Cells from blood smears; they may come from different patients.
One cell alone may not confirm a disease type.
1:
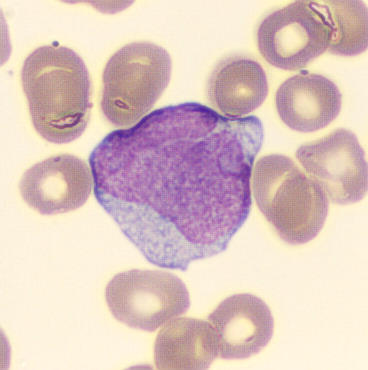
Acute promyelocytic leukemia (AML-M3) cell.
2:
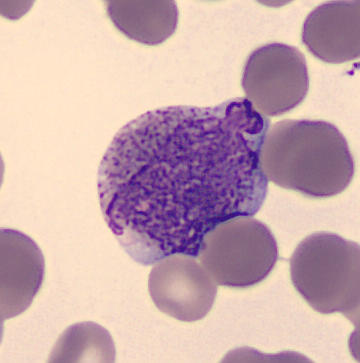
Promyelocyte.
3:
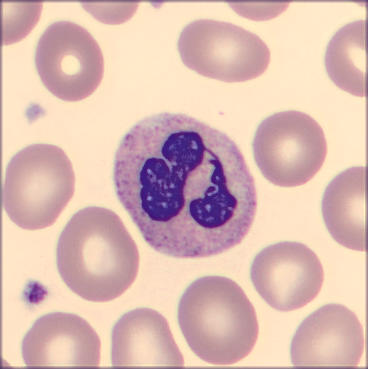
Neutrophil.
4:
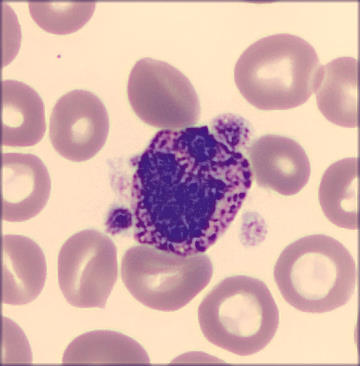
Basophil.